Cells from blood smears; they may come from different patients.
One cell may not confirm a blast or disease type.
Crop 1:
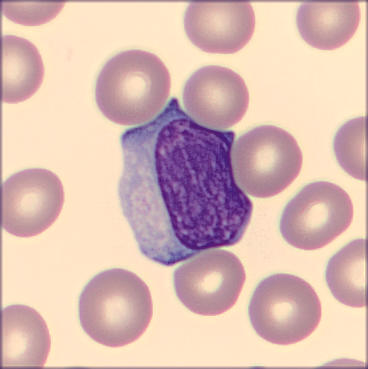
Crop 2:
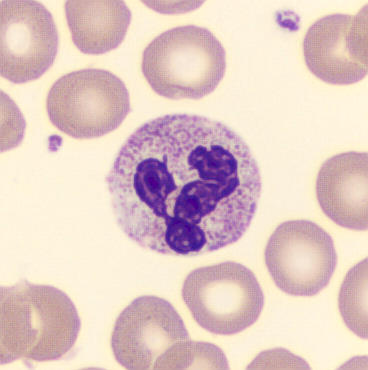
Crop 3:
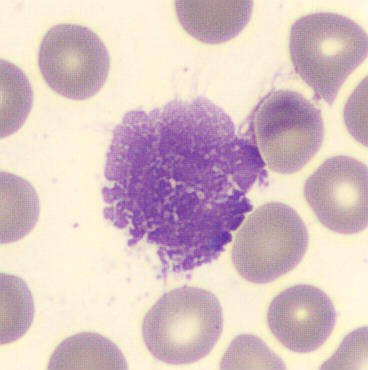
Crop 1: hyperbasophilic/activated lymphocyte
Crop 2: neutrophil
Crop 3: lysed cell